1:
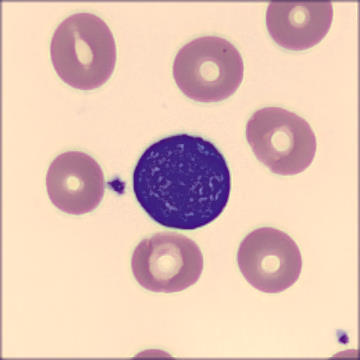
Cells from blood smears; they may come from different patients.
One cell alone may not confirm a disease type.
Lymphoblast.
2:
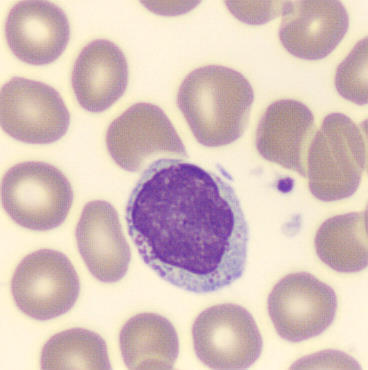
Large granular lymphocyte.
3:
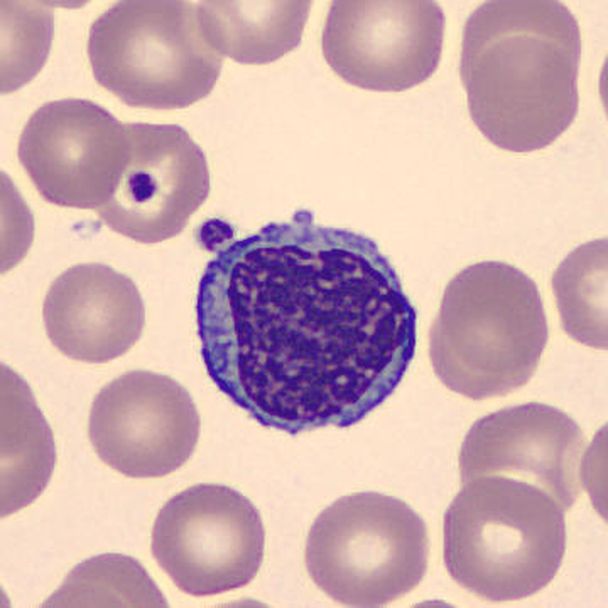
Marginal zone lymphoma cell.
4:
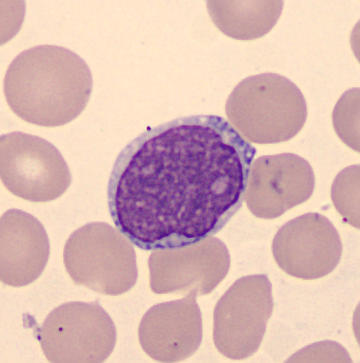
Mantle cell lymphoma cell.
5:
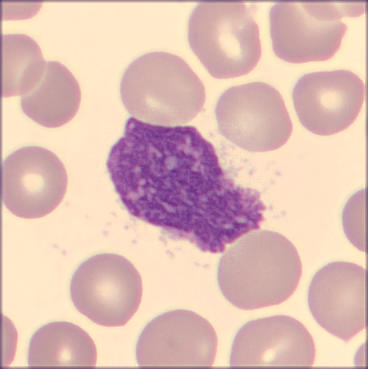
Lysed cell.
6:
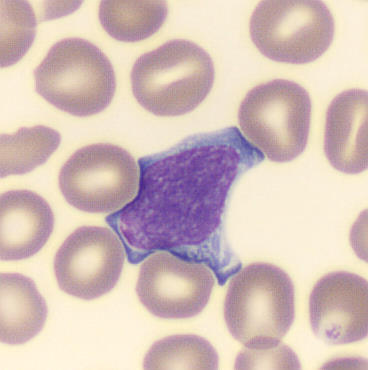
Hyperbasophilic/activated lymphocyte.